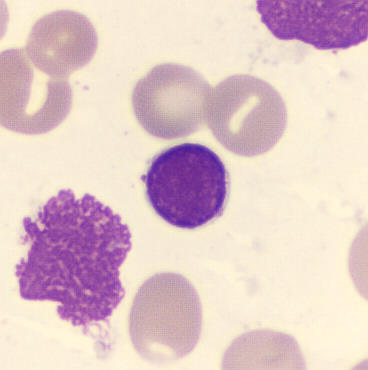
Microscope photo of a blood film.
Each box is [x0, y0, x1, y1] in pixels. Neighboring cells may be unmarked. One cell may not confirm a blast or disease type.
Lysed cell: [1, 176, 132, 345]
Follicular lymphoma cell: [141, 139, 231, 231]